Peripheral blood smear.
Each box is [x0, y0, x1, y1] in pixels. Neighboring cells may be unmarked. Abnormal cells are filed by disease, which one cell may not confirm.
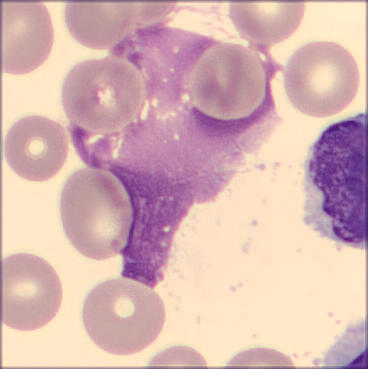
[88, 50, 257, 277]: lysed cell